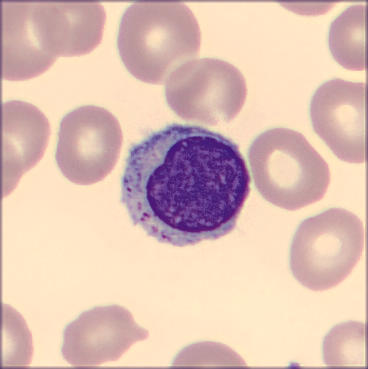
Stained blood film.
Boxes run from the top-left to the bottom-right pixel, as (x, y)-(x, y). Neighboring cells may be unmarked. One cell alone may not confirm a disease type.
Large granular lymphocyte: (114, 115)-(245, 241)